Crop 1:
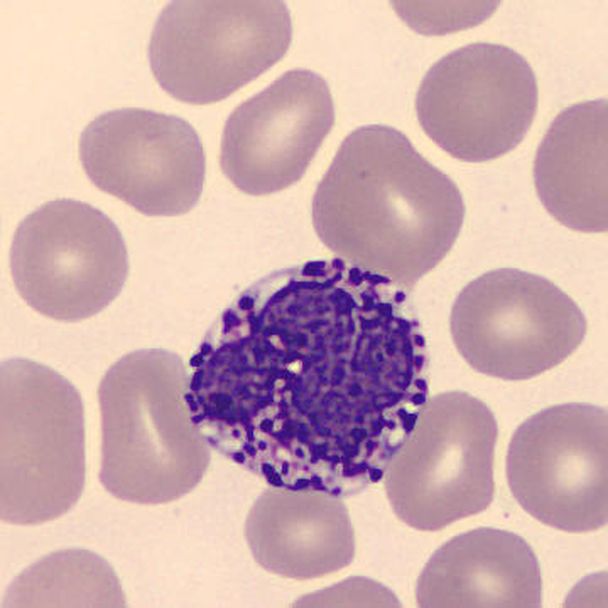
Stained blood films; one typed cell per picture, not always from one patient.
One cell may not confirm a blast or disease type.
Basophil.
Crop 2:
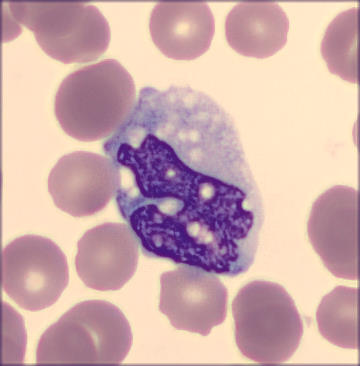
Monocyte.
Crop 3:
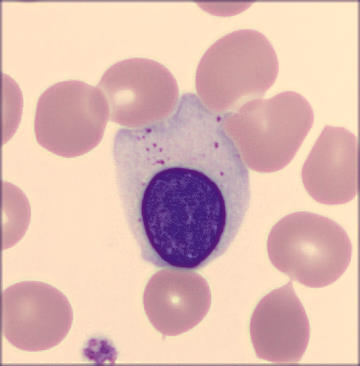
Large granular lymphocyte.
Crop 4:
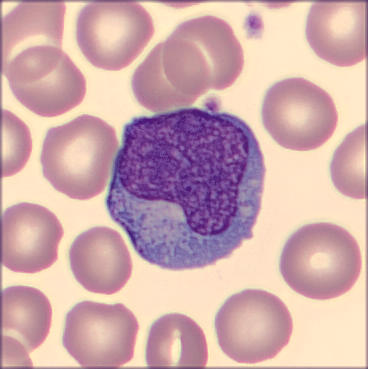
Hyperbasophilic/activated lymphocyte.
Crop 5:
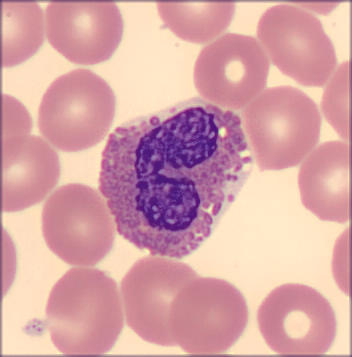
Eosinophil.
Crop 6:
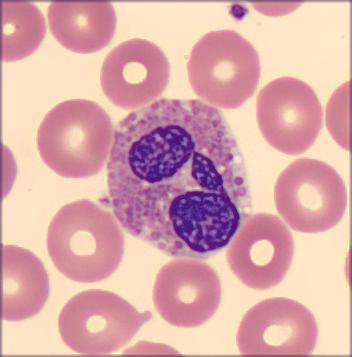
Eosinophil.
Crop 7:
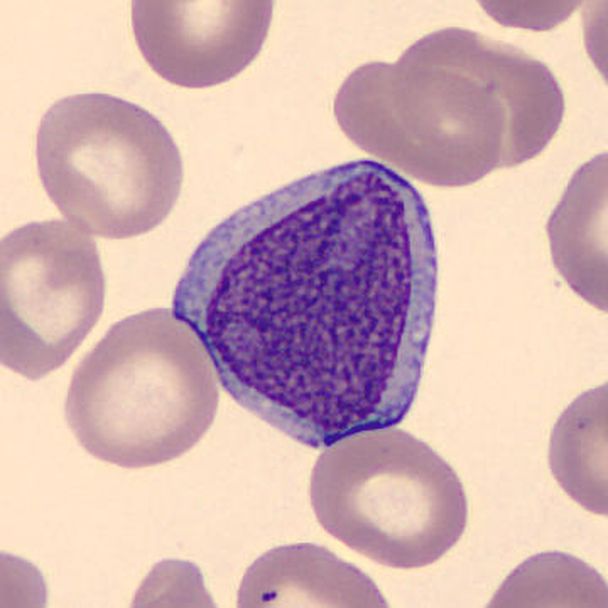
Myeloblast.
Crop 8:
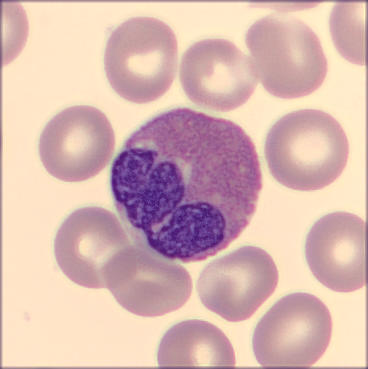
Eosinophil.